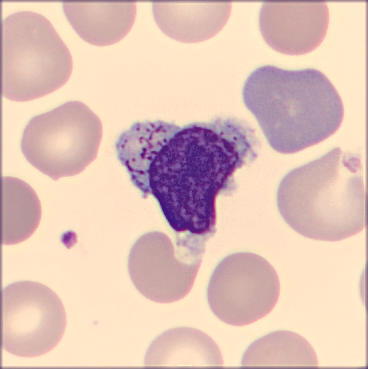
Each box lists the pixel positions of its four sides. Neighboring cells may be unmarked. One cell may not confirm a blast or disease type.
Peripheral blood smear.
Large granular lymphocyte: left=114, top=115, right=258, bottom=261